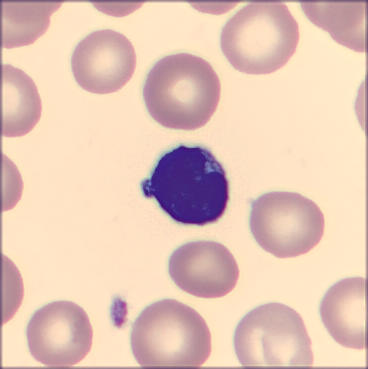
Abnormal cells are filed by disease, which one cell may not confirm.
Stained blood film.
Cell type: lymphocyte.